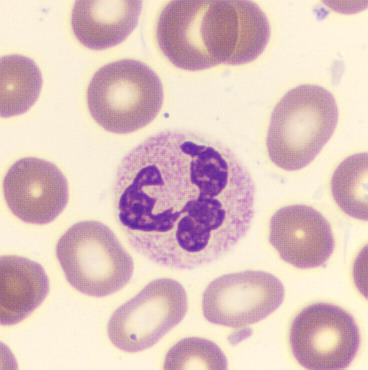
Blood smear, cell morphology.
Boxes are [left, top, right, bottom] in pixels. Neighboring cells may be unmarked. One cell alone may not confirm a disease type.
Neutrophil: [110, 126, 257, 272]